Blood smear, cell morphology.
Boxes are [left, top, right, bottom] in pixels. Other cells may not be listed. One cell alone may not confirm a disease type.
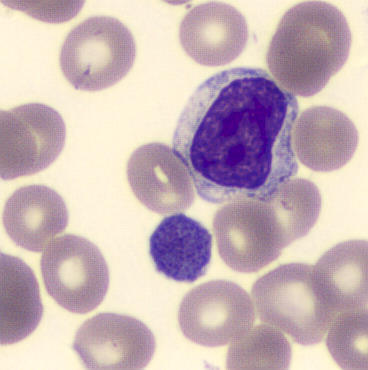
Giant platelet: [144, 213, 216, 283]